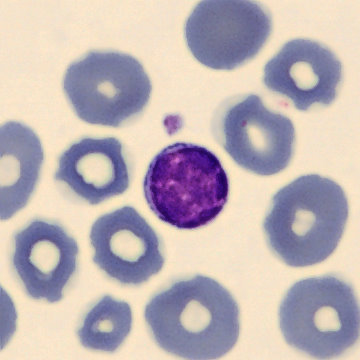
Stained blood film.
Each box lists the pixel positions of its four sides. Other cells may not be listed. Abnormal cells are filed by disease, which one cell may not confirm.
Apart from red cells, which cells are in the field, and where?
Chronic lymphocytic leukemia cell: left=141, top=140, right=230, bottom=230